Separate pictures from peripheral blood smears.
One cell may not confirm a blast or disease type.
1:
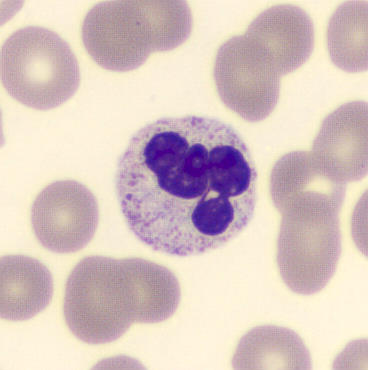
Neutrophil.
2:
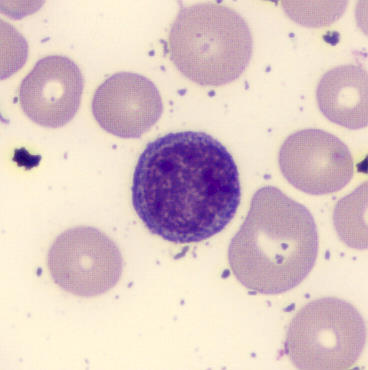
Lymphoblast.
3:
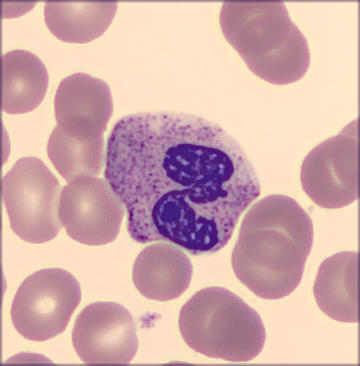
Neutrophil.
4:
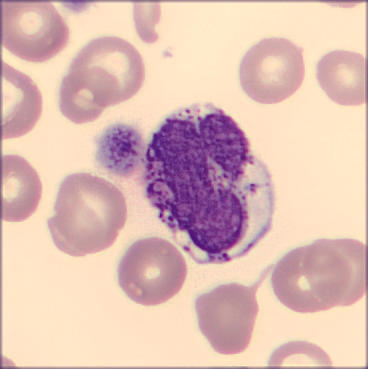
Basophil.